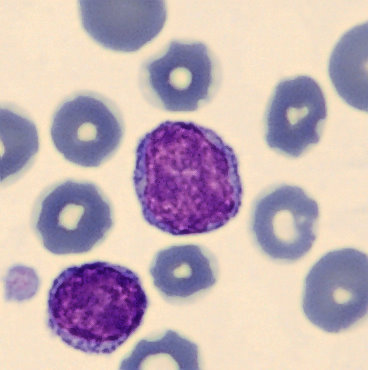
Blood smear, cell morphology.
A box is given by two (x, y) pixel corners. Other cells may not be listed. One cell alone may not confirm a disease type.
Chronic lymphocytic leukemia cell: (45, 258)-(148, 355)
Chronic lymphocytic leukemia cell: (130, 117)-(244, 238)